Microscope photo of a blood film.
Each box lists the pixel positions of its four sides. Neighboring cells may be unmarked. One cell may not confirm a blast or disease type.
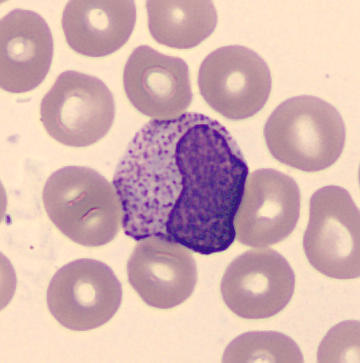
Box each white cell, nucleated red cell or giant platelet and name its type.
Metamyelocyte: left=109, top=110, right=250, bottom=256